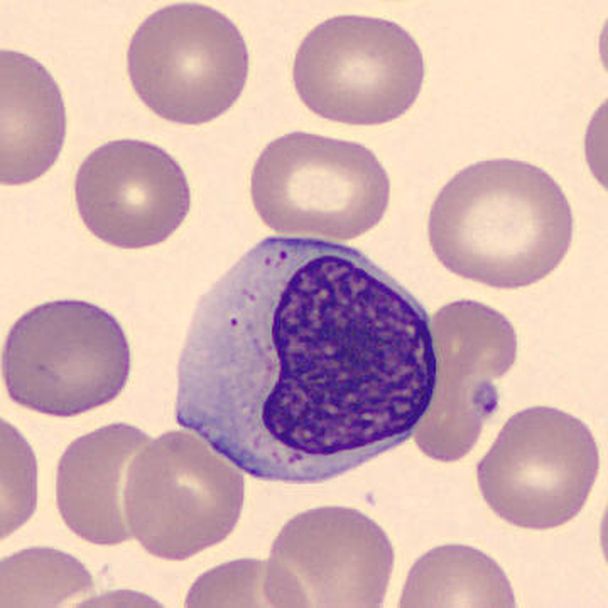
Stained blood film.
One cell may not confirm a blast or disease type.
Hyperbasophilic/activated lymphocyte.